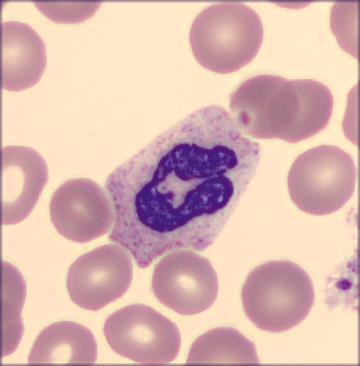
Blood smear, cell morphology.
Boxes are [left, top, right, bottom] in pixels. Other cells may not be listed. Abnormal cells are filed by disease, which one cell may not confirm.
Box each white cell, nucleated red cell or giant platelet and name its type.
Neutrophil: [105, 107, 260, 269]